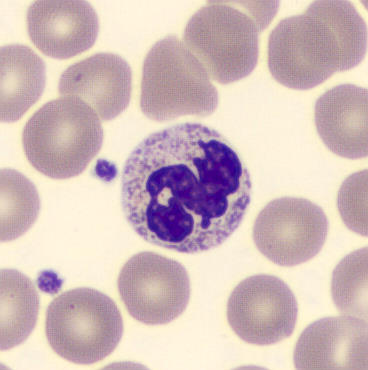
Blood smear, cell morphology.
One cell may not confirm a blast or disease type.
This is a neutrophil.